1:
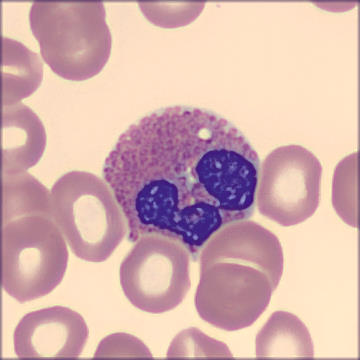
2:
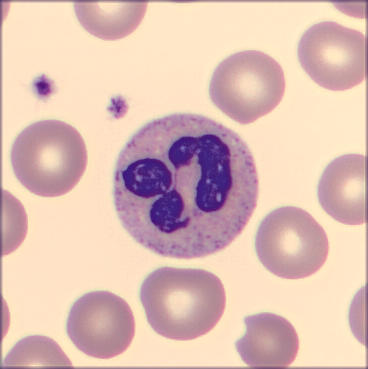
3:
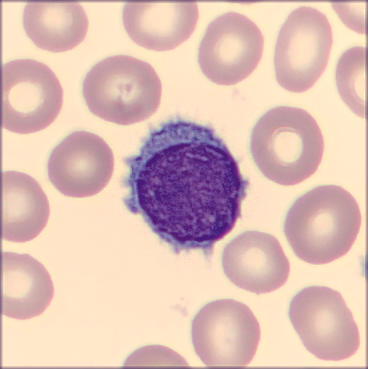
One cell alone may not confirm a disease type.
Stained blood films; one typed cell per picture, not always from one patient.
1: eosinophil
2: neutrophil
3: marginal zone lymphoma cell